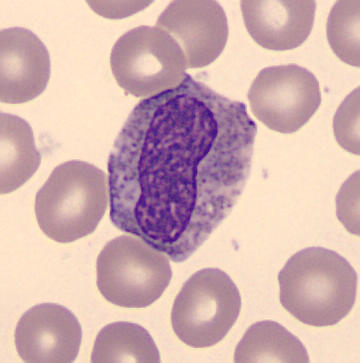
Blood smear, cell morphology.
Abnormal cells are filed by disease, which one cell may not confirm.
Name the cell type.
The cell is a myelocyte.